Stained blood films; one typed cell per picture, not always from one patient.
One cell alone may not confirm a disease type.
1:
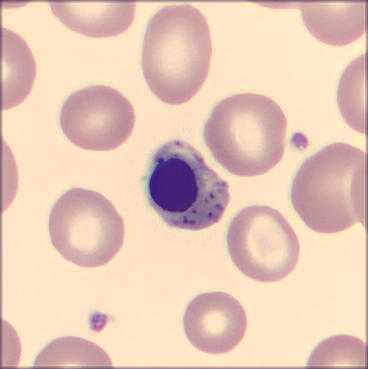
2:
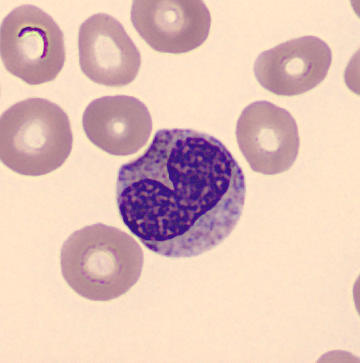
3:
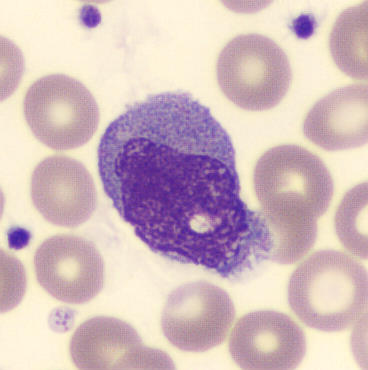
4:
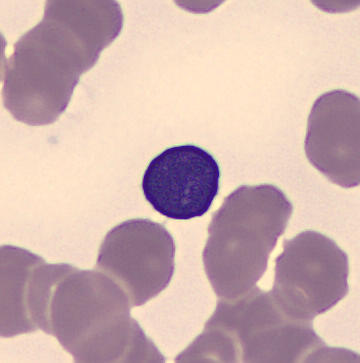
1: erythroblast
2: metamyelocyte
3: monocyte
4: lymphocyte